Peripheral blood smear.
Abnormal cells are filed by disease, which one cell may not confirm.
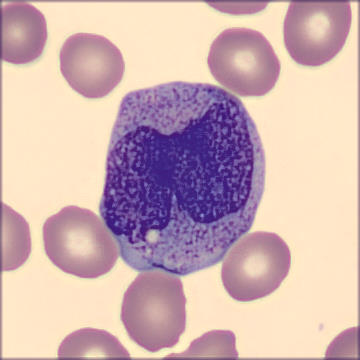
The cell is an acute promyelocytic leukemia (AML-M3) cell.